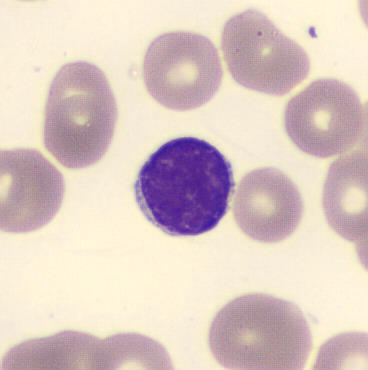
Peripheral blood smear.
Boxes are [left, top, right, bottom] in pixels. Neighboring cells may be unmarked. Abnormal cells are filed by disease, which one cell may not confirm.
Lymphocyte: [133, 133, 236, 239]